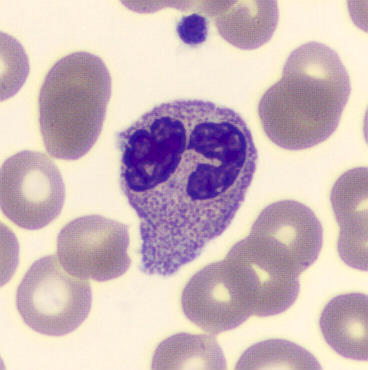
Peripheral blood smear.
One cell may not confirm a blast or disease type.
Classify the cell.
This is a neutrophil.